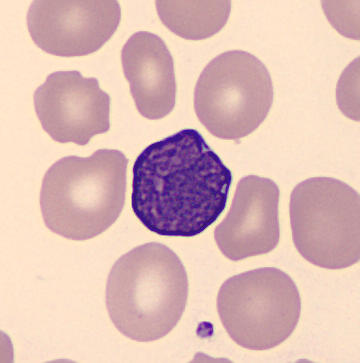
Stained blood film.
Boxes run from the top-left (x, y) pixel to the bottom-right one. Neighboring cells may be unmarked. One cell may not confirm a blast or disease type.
(129, 126) to (232, 238): follicular lymphoma cell